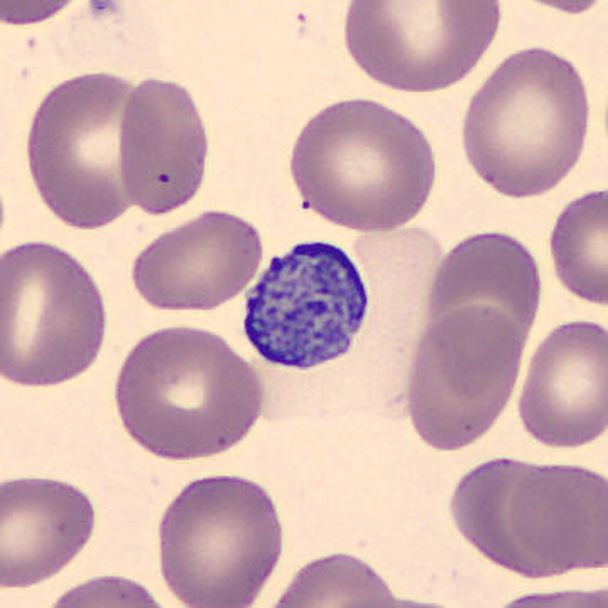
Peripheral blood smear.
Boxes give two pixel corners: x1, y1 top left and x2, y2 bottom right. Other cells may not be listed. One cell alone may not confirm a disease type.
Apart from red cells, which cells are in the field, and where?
Giant platelet: x1=245 y1=238 x2=369 y2=367